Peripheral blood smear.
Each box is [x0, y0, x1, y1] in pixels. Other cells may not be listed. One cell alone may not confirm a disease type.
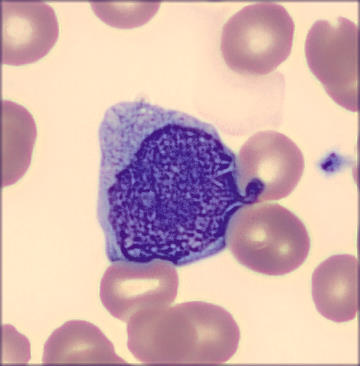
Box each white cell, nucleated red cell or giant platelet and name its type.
Myeloblast: [93, 100, 241, 270]